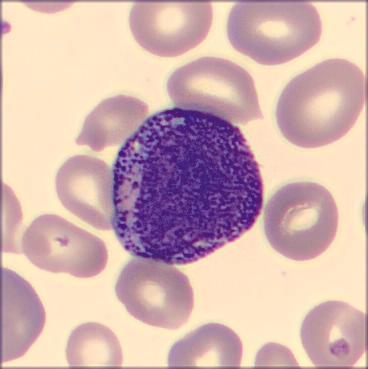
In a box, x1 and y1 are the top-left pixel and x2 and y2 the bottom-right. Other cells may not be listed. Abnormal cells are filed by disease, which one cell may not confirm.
Microscope photo of a blood film.
Myelocyte: x1=109 y1=105 x2=263 y2=265